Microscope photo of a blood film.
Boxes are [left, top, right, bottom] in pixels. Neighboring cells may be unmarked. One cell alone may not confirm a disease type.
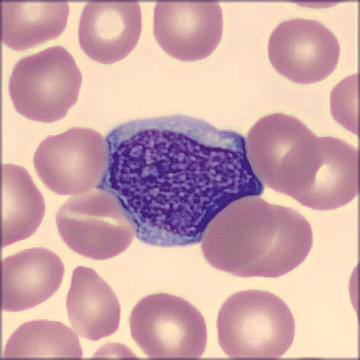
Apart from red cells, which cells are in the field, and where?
Undifferentiated blast: [96, 112, 260, 249]